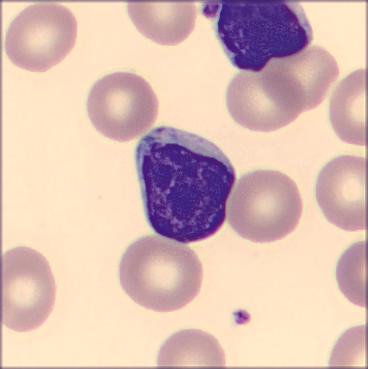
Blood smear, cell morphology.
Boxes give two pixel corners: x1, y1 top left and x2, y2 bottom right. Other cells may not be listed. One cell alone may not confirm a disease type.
Chronic lymphocytic leukemia cell: x1=133 y1=124 x2=235 y2=243
Chronic lymphocytic leukemia cell: x1=219 y1=0 x2=301 y2=57